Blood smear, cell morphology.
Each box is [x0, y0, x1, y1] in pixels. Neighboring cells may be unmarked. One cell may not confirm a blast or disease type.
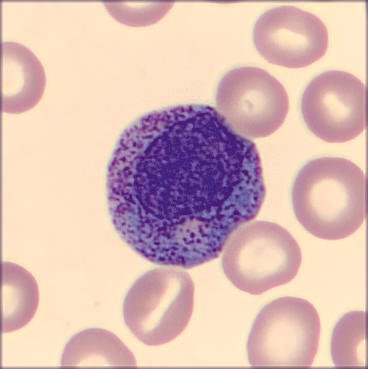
Promyelocyte: [103, 102, 266, 269]